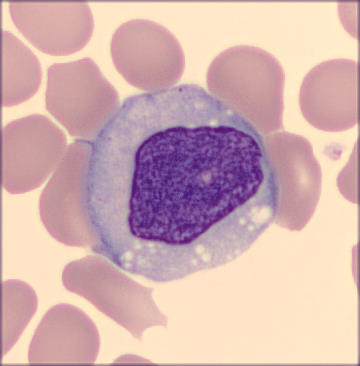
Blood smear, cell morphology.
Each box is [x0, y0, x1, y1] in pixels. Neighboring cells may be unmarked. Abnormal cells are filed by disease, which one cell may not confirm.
Monocyte: [78, 81, 276, 284]